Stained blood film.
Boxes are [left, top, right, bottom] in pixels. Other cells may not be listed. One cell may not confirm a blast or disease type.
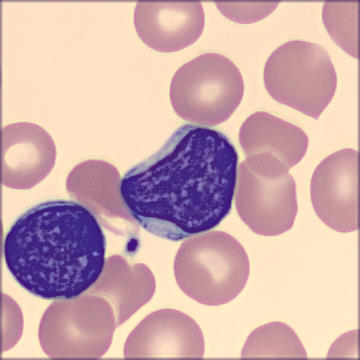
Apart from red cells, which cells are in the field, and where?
Chronic lymphocytic leukemia cell: [5, 198, 107, 299]
Chronic lymphocytic leukemia cell: [119, 122, 239, 241]